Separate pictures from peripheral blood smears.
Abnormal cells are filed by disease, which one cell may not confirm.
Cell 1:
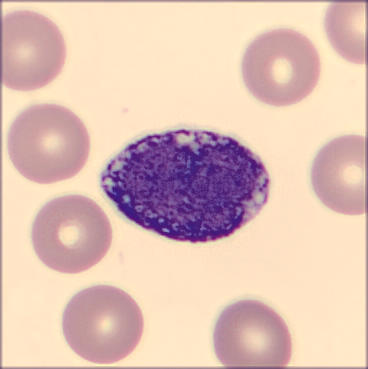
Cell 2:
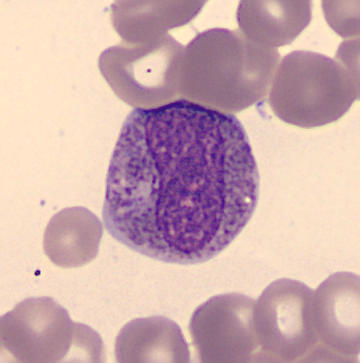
Cell 1: basophil
Cell 2: promyelocyte